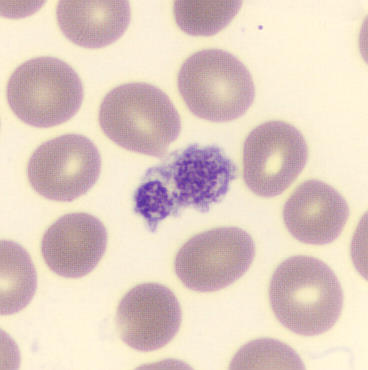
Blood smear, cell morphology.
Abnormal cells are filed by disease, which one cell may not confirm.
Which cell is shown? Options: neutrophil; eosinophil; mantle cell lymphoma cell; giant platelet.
Giant platelet.